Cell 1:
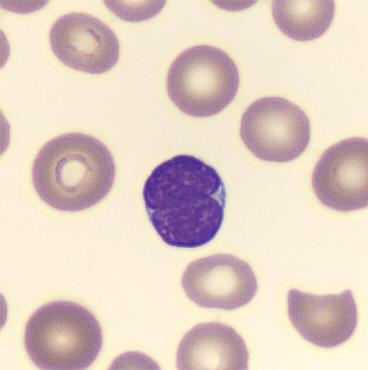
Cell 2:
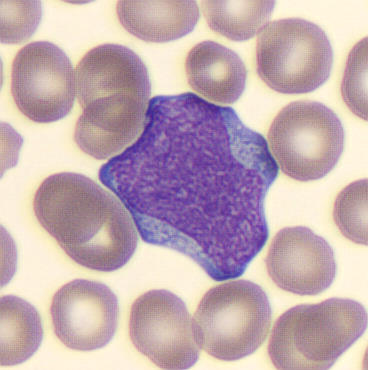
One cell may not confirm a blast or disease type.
Stained blood films; one typed cell per picture, not always from one patient.
Cell 1: follicular lymphoma cell
Cell 2: myeloblast